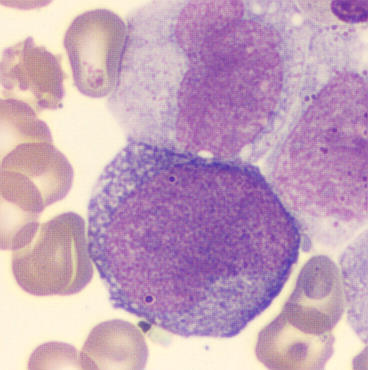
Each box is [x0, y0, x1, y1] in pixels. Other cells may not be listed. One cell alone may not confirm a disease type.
Stained blood film.
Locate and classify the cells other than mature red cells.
Monoblast: [86, 130, 296, 337]
Monocyte: [100, 10, 248, 119]